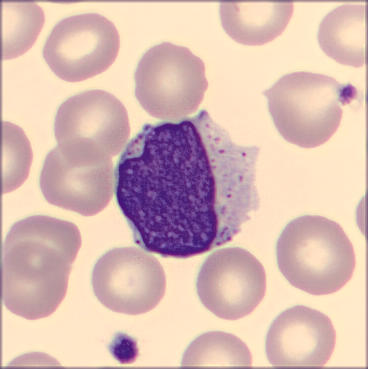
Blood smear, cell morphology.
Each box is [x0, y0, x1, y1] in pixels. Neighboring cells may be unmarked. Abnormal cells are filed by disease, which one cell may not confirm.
Large granular lymphocyte: [113, 111, 256, 260]